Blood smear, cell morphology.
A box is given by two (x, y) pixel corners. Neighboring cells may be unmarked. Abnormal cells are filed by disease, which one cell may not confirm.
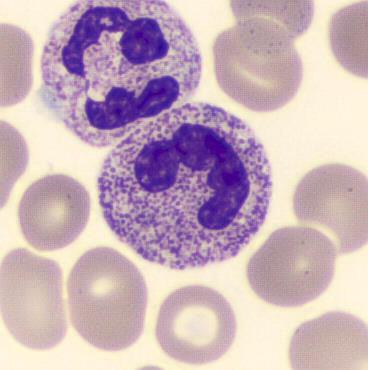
Neutrophil: (36, 0)-(204, 150)
Neutrophil: (93, 100)-(275, 272)